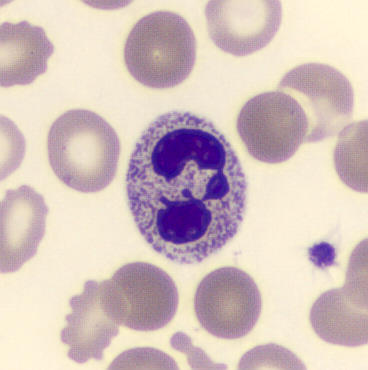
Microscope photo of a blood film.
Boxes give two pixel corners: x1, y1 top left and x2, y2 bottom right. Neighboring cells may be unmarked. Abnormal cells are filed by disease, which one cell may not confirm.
x1=124 y1=108 x2=251 y2=266: neutrophil